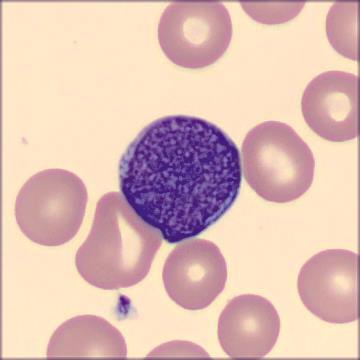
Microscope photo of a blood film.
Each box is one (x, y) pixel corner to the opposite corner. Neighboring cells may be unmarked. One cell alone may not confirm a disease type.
Undifferentiated blast: (118, 112) to (243, 244)